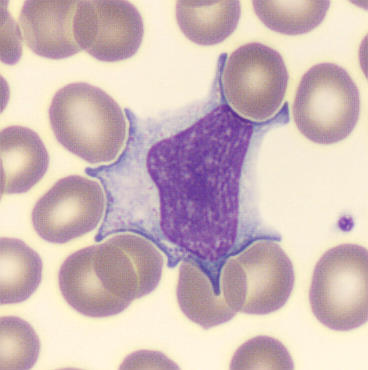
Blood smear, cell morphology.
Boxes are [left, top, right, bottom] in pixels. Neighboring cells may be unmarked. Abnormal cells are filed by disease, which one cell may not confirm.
Hyperbasophilic/activated lymphocyte: [93, 101, 265, 279]